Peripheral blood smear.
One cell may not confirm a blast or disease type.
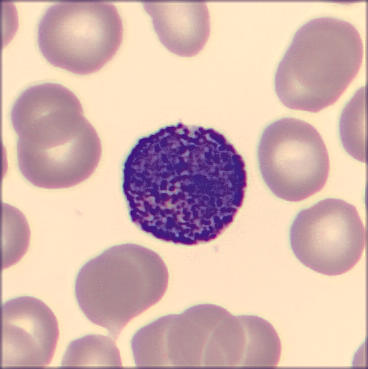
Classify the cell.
Basophil.